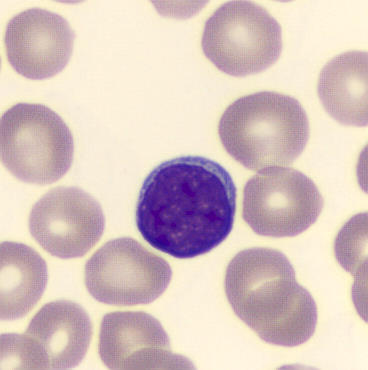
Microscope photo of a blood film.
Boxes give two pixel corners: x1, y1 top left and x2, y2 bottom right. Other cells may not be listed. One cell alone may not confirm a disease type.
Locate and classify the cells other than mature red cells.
Marginal zone lymphoma cell: x1=133 y1=152 x2=238 y2=260